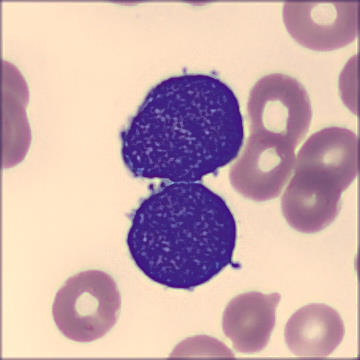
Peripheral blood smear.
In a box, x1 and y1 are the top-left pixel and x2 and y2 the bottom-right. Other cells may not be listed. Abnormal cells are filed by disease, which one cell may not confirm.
x1=119 y1=70 x2=245 y2=184: undifferentiated blast
x1=125 y1=183 x2=239 y2=289: undifferentiated blast